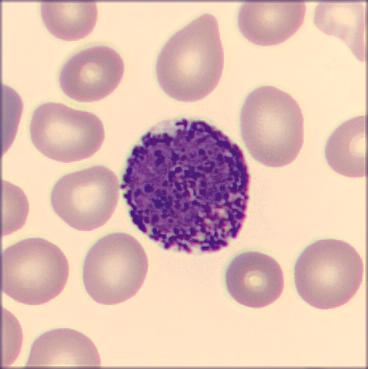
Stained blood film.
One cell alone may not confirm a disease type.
Classified as a basophil.